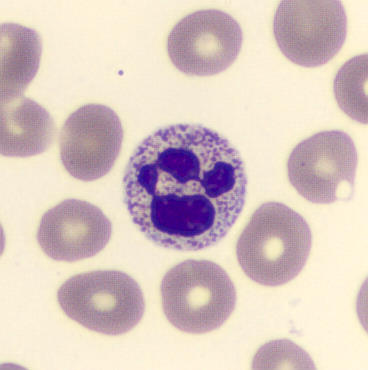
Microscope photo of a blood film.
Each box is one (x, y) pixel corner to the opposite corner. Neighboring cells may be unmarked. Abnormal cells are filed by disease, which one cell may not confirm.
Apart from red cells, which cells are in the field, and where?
Neutrophil: (121, 120) to (250, 253)